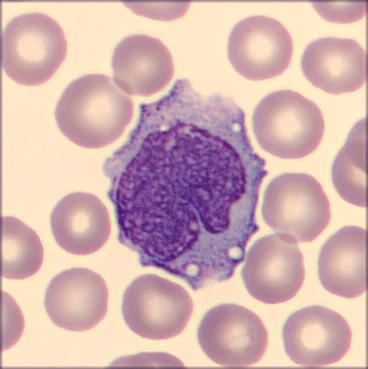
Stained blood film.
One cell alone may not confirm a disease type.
Monocyte.